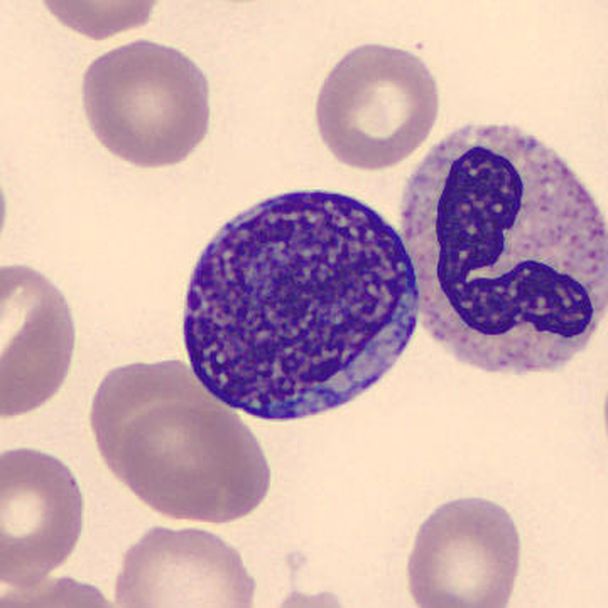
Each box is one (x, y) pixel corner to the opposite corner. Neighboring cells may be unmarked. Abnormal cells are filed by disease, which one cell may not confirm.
Microscope photo of a blood film.
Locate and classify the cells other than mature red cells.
Monoblast: (126, 172) to (378, 412)
Neutrophil: (399, 116) to (608, 378)